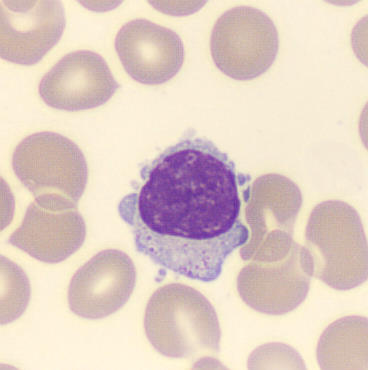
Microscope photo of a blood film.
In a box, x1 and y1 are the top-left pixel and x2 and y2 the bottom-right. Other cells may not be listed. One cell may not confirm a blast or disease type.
Large granular lymphocyte: x1=119 y1=135 x2=249 y2=284